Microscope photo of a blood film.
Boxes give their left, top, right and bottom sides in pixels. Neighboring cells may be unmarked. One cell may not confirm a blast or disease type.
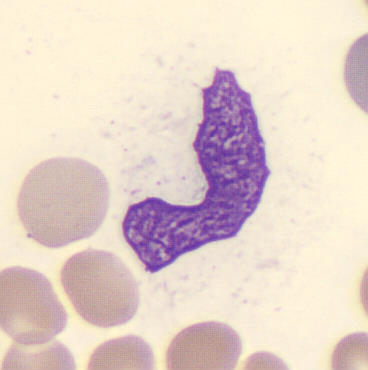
Lysed cell: left=106, top=50, right=280, bottom=287